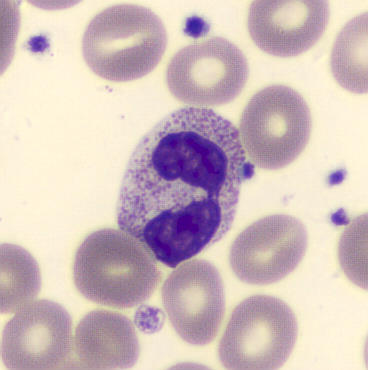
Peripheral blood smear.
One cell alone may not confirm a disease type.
The cell is a neutrophil.